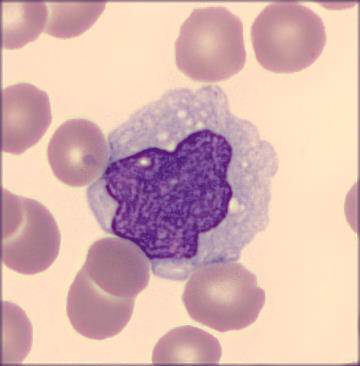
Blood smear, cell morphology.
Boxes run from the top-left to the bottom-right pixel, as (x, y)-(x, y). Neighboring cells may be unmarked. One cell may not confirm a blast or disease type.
Monocyte: (88, 86)-(273, 283)